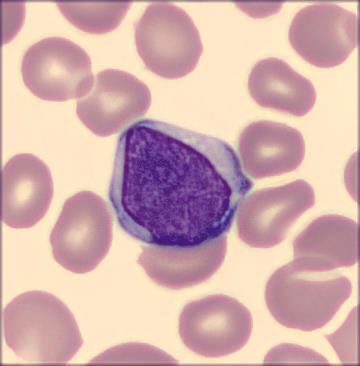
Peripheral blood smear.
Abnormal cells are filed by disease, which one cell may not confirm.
Cell type: hyperbasophilic/activated lymphocyte.